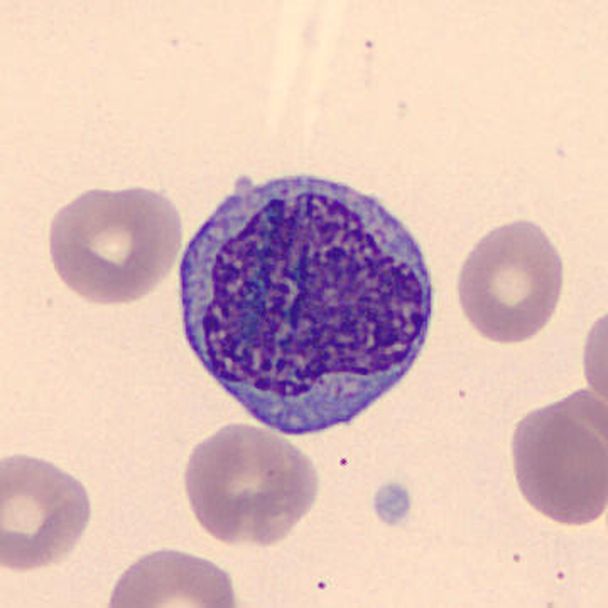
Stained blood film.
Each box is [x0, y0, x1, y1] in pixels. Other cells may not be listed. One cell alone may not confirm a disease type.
[178, 172, 437, 436]: monoblast